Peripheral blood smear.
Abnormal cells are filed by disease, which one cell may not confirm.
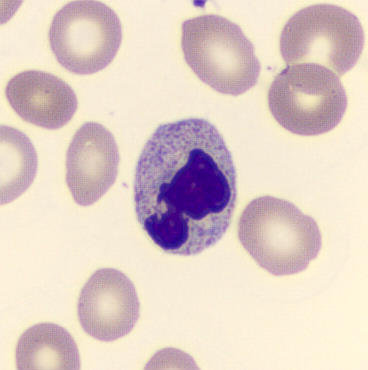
Cell type: neutrophil.